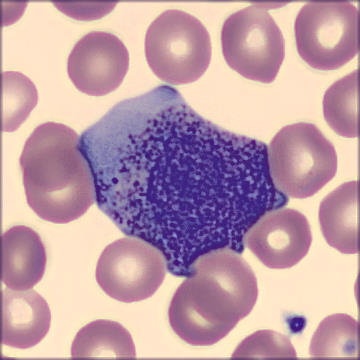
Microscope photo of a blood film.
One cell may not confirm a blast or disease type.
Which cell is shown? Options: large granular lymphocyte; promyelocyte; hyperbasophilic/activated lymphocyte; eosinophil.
This is a promyelocyte.